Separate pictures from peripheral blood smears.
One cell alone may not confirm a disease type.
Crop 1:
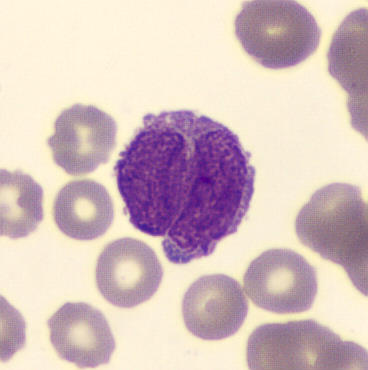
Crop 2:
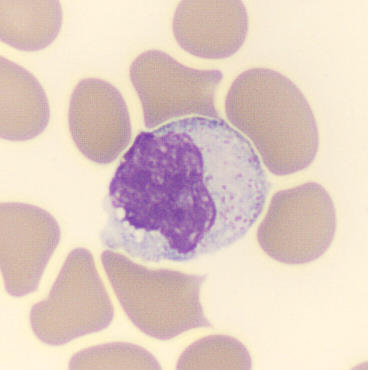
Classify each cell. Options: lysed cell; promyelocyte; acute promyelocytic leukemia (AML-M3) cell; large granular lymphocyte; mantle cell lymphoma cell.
Crop 1: acute promyelocytic leukemia (AML-M3) cell
Crop 2: large granular lymphocyte